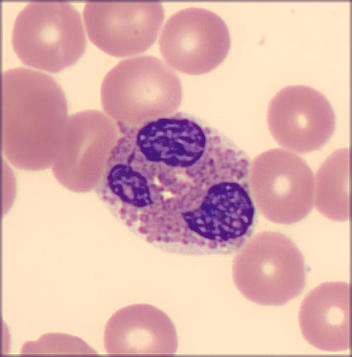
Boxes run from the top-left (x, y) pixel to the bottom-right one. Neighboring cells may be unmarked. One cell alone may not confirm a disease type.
Blood smear, cell morphology.
Eosinophil: (97, 113) to (256, 259)